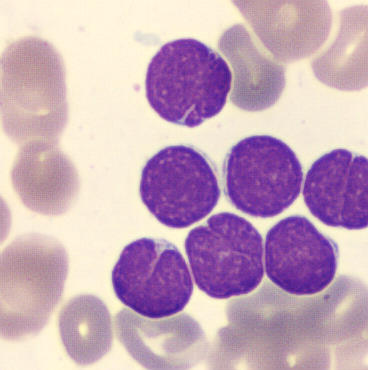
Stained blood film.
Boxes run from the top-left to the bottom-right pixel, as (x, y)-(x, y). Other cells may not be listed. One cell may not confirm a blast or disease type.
6 cells are marked: follicular lymphoma cell (6).
Follicular lymphoma cell: (108, 234)-(195, 317)
Follicular lymphoma cell: (135, 141)-(221, 230)
Follicular lymphoma cell: (142, 35)-(233, 129)
Follicular lymphoma cell: (222, 135)-(302, 217)
Follicular lymphoma cell: (258, 200)-(343, 287)
Follicular lymphoma cell: (302, 147)-(367, 230)